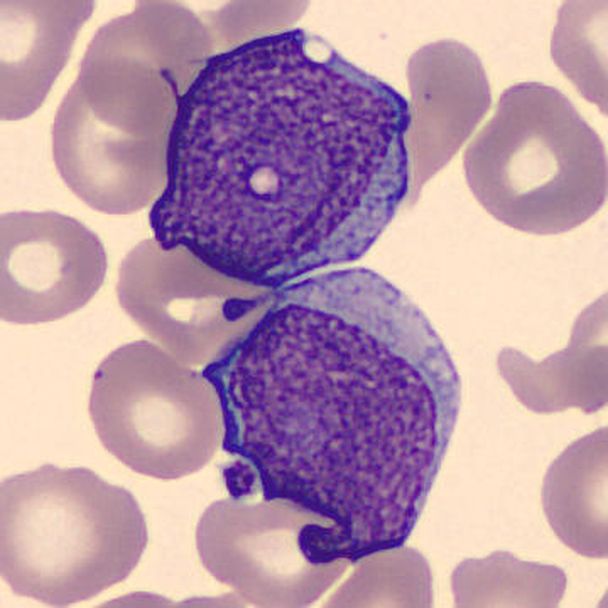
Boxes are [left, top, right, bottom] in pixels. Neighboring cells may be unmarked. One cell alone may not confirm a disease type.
Blood smear, cell morphology.
[149, 26, 409, 292]: myeloblast
[201, 266, 464, 560]: myeloblast